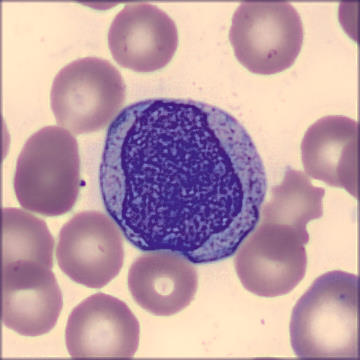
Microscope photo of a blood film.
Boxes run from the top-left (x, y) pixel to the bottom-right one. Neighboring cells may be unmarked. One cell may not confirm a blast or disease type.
Acute promyelocytic leukemia (AML-M3) cell: (95, 96) to (270, 265)